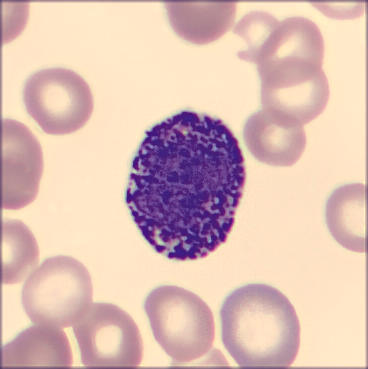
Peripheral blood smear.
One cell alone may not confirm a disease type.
Classified as a basophil.